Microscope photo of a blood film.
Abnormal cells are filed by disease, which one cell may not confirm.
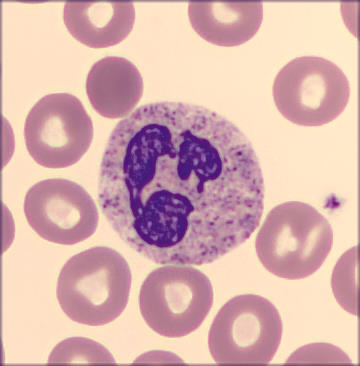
Classified as a neutrophil.